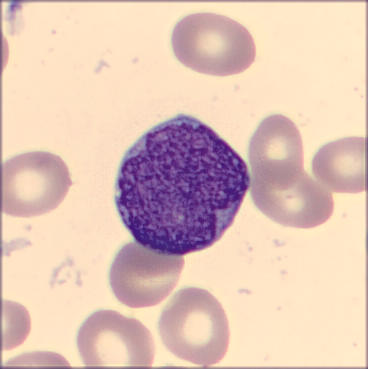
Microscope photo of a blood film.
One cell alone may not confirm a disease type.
Cell type: acute promyelocytic leukemia (AML-M3) cell.